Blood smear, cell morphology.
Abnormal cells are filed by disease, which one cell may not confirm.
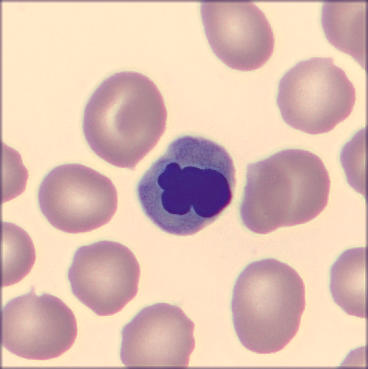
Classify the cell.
Erythroblast.